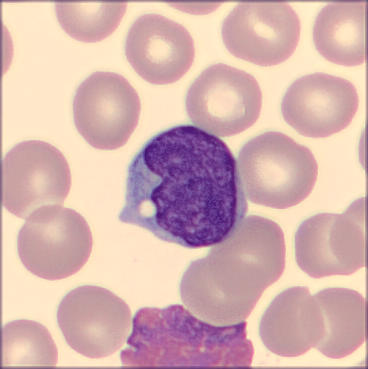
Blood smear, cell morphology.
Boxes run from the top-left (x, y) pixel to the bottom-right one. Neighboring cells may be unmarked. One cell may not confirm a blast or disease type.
Lysed cell: (91, 283) to (273, 369)
Chronic lymphocytic leukemia cell: (122, 122) to (243, 250)